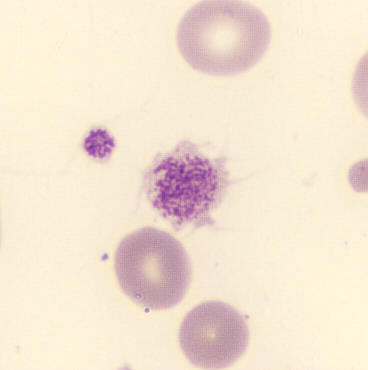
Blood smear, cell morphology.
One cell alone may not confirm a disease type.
Giant platelet.